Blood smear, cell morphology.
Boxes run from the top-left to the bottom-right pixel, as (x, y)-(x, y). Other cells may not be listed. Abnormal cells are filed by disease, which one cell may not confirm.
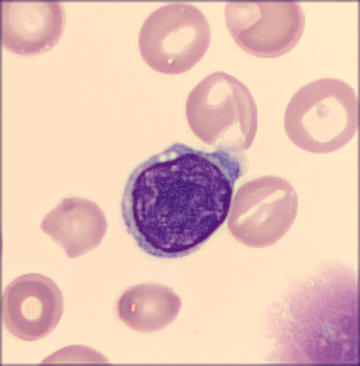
(121, 139)-(242, 260): chronic lymphocytic leukemia cell